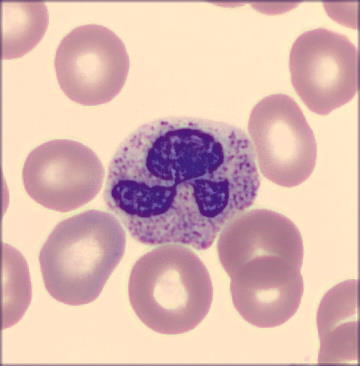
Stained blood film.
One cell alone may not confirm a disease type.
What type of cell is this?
Neutrophil.